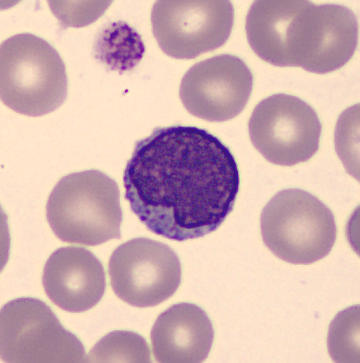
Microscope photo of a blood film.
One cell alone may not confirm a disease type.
Classified as a large granular lymphocyte.